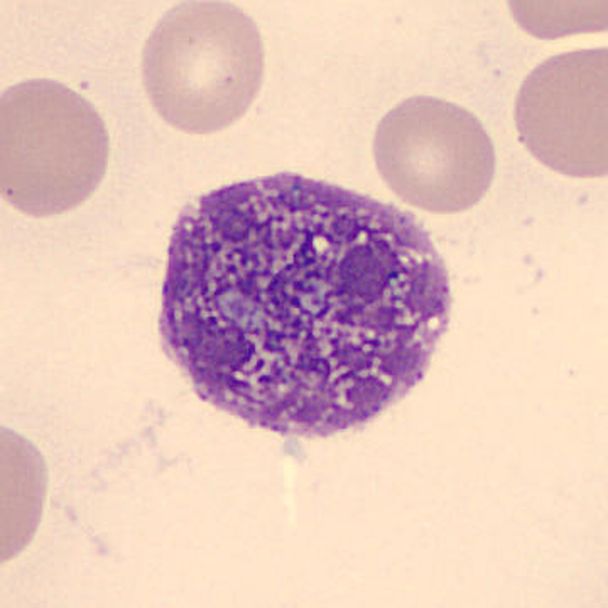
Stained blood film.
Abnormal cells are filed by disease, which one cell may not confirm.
The cell is a lysed cell.